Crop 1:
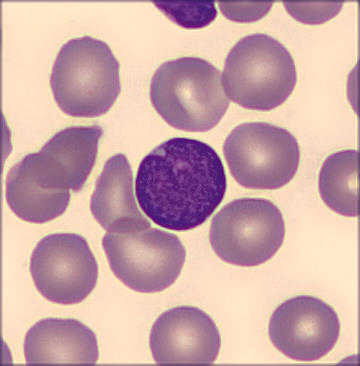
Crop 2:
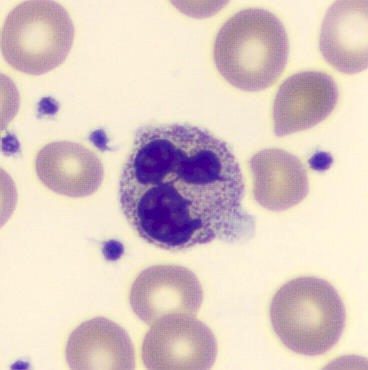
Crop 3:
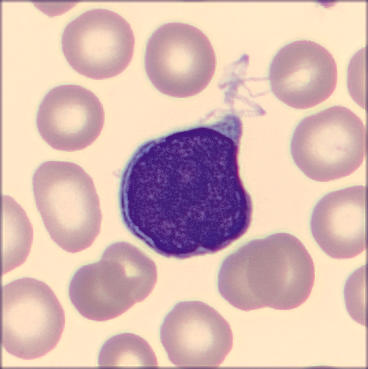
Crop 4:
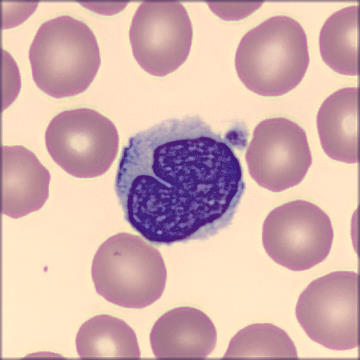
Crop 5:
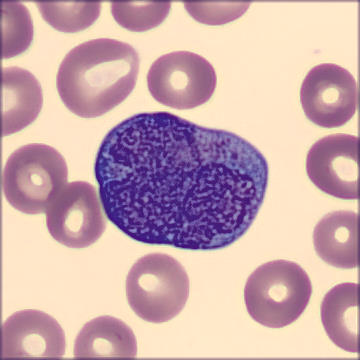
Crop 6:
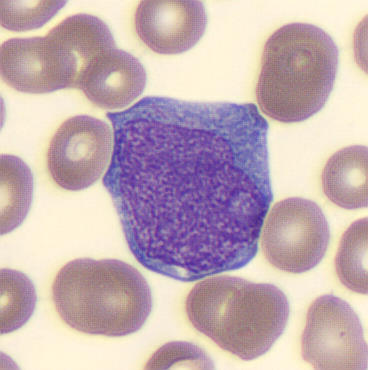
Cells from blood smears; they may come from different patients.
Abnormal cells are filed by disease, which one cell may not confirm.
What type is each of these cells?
Crop 1: follicular lymphoma cell
Crop 2: neutrophil
Crop 3: Sézary cell
Crop 4: chronic lymphocytic leukemia cell
Crop 5: acute promyelocytic leukemia (AML-M3) cell
Crop 6: myeloblast